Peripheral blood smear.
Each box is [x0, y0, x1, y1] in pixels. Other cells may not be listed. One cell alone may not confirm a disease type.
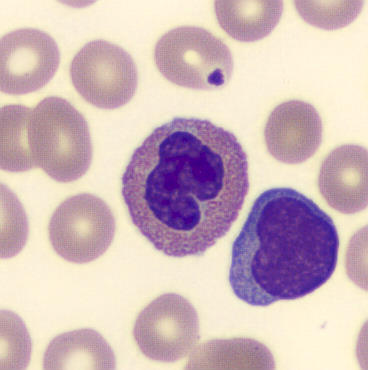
Eosinophil: [119, 114, 253, 261]
Lymphocyte: [219, 176, 328, 299]